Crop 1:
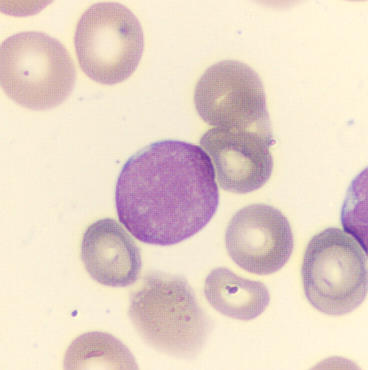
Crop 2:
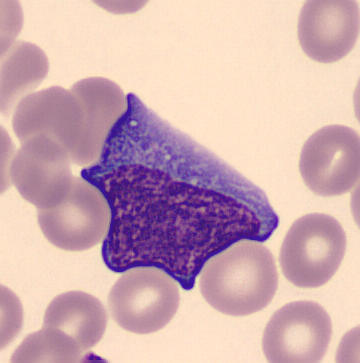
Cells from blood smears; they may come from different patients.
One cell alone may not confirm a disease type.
Crop 1: lymphoblast
Crop 2: hyperbasophilic/activated lymphocyte